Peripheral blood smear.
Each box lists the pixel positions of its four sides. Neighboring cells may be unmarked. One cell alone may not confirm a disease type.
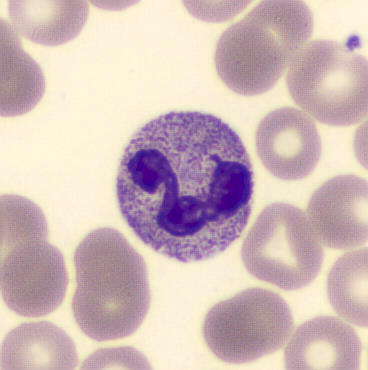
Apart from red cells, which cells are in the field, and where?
Neutrophil: left=114, top=107, right=257, bottom=265